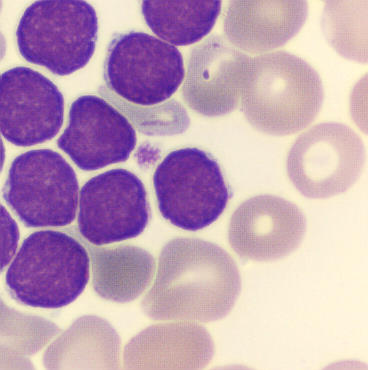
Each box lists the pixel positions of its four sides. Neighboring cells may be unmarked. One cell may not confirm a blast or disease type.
Peripheral blood smear.
6 cells are marked: follicular lymphoma cell (6).
Follicular lymphoma cell: left=1, top=236, right=83, bottom=311
Follicular lymphoma cell: left=4, top=152, right=84, bottom=224
Follicular lymphoma cell: left=54, top=94, right=127, bottom=159
Follicular lymphoma cell: left=78, top=169, right=149, bottom=243
Follicular lymphoma cell: left=101, top=28, right=183, bottom=102
Follicular lymphoma cell: left=151, top=126, right=250, bottom=233